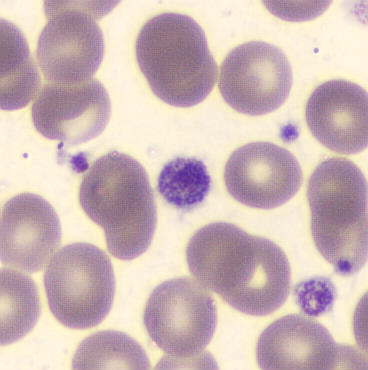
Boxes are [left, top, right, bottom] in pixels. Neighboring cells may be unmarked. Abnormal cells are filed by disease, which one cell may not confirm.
Blood smear, cell morphology.
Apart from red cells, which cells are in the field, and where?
Giant platelet: [154, 147, 212, 217]